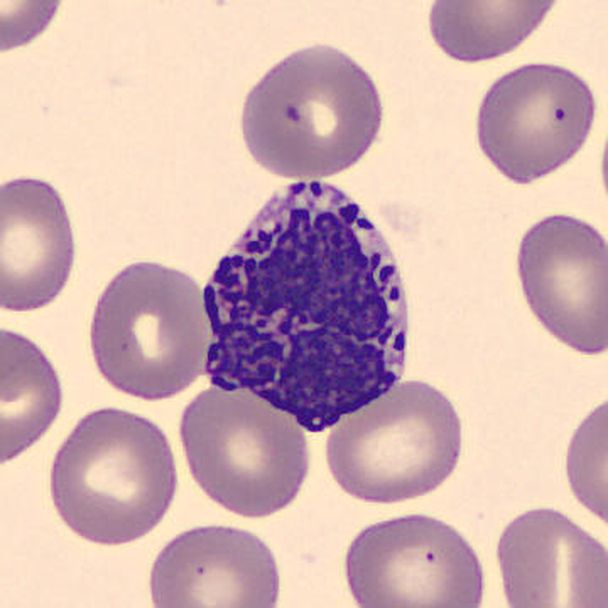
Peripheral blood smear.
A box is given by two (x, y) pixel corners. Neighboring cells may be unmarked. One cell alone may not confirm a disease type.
(199, 179)-(414, 434): basophil